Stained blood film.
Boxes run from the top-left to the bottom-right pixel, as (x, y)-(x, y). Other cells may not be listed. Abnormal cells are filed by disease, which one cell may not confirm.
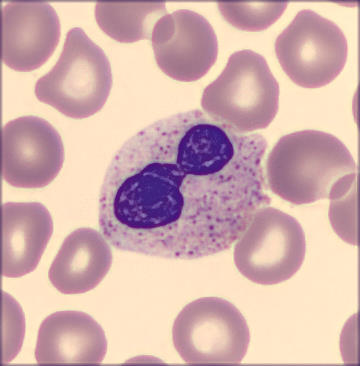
Neutrophil: (96, 108)-(267, 262)